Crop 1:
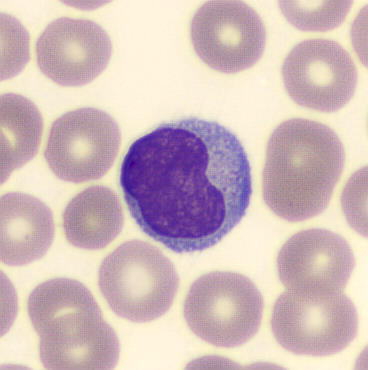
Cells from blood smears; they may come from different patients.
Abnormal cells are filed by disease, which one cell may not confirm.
Hyperbasophilic/activated lymphocyte.
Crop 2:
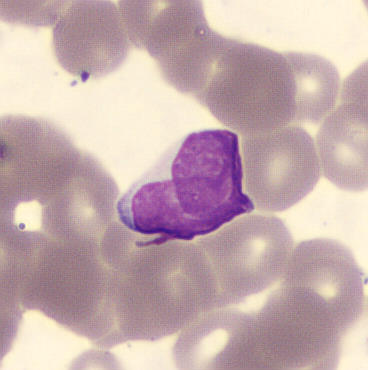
Sézary cell.
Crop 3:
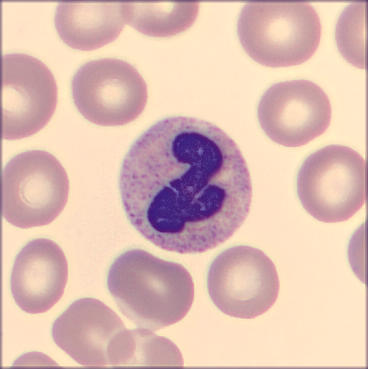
Neutrophil.
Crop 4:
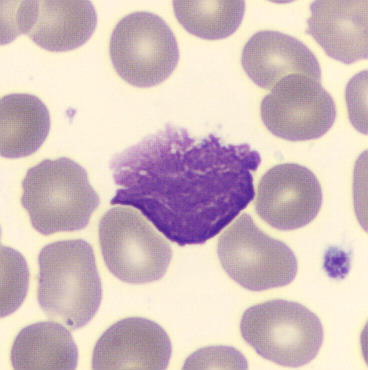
Lysed cell.
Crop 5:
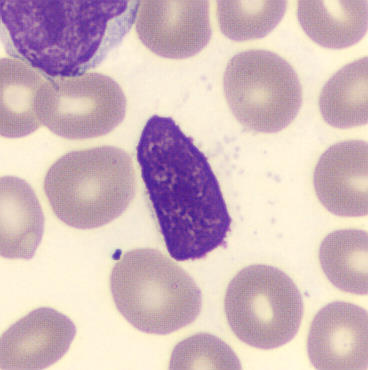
Lysed cell.
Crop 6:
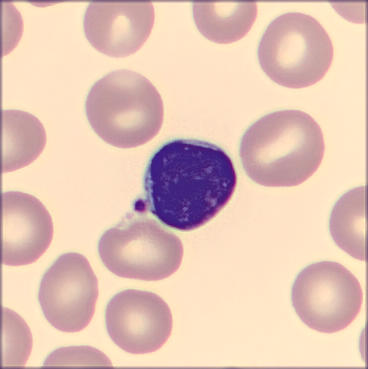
Chronic lymphocytic leukemia cell.